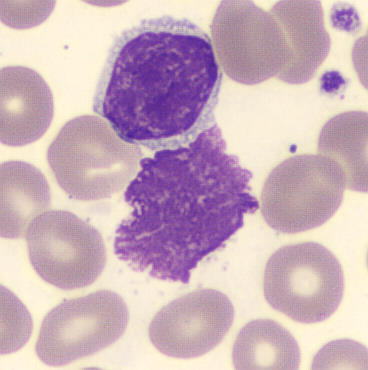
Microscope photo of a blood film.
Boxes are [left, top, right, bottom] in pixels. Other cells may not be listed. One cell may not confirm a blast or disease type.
Lysed cell: [113, 133, 257, 284]